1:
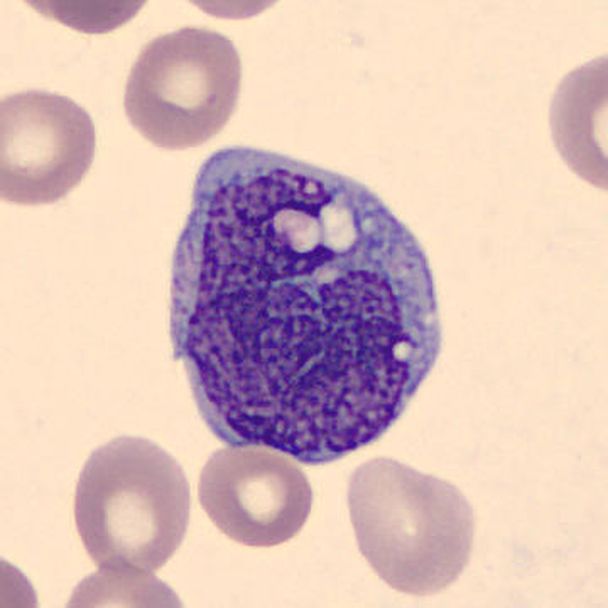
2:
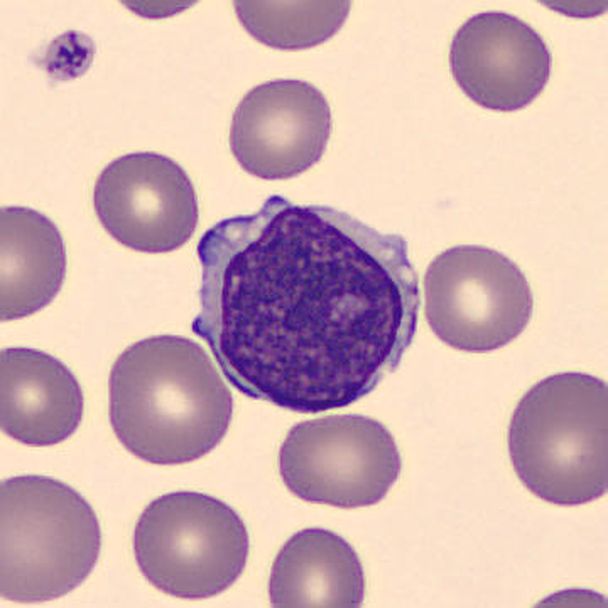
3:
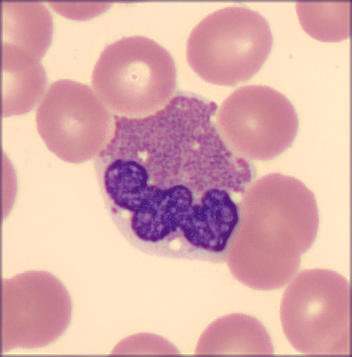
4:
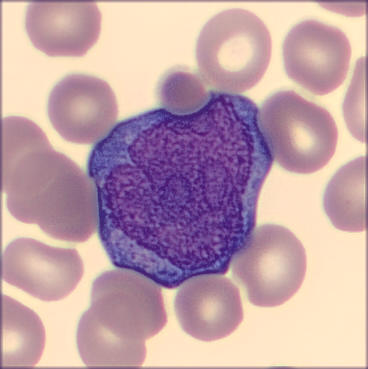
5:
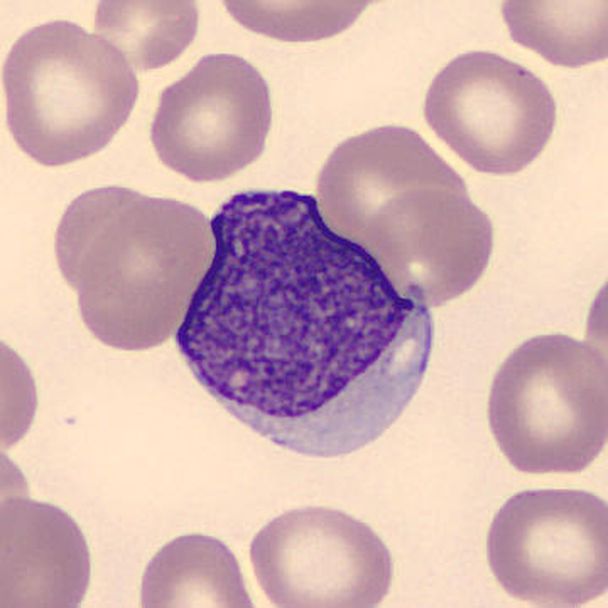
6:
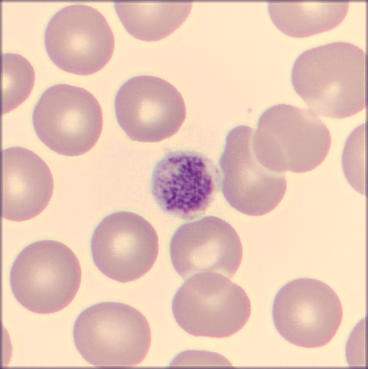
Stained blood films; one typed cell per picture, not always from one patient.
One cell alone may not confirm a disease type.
1: monoblast
2: marginal zone lymphoma cell
3: eosinophil
4: myeloblast
5: myeloblast
6: giant platelet